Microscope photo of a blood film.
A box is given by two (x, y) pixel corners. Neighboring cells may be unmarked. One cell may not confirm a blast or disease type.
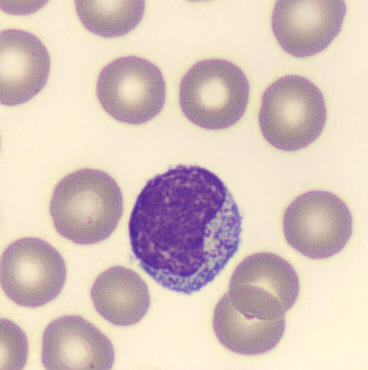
Large granular lymphocyte: (125, 161)-(245, 296)